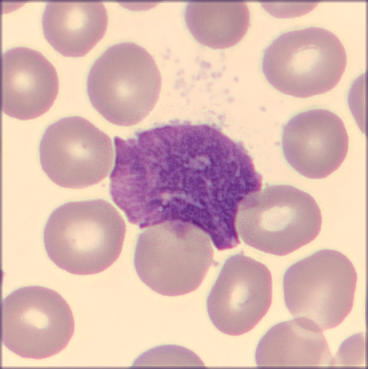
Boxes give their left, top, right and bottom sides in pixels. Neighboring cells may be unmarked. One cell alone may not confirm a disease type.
Blood smear, cell morphology.
Lysed cell: left=108, top=116, right=259, bottom=248